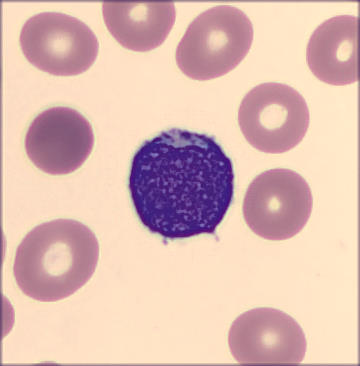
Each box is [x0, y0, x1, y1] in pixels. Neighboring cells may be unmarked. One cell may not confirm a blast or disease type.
Blood smear, cell morphology.
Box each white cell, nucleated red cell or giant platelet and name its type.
Lymphoblast: [126, 125, 235, 241]